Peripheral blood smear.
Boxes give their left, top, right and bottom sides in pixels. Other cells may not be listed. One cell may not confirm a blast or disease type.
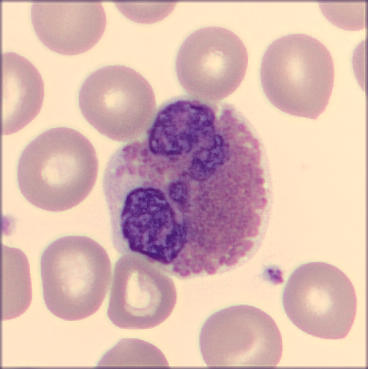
left=101, top=97, right=272, bottom=278: eosinophil